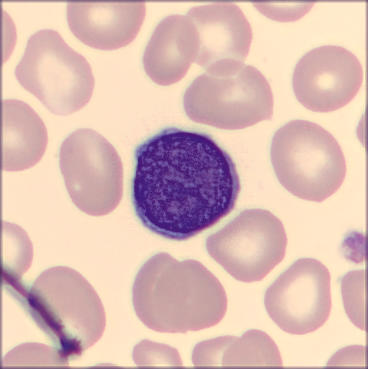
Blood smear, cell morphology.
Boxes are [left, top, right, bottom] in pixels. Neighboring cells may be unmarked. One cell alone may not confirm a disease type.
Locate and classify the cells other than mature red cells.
Sézary cell: [129, 125, 241, 240]